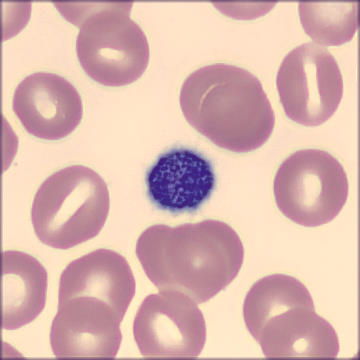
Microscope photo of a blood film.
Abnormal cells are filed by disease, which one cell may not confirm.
This is a giant platelet.